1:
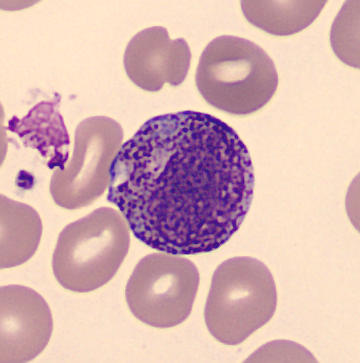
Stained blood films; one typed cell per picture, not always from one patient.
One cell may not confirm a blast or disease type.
Promyelocyte.
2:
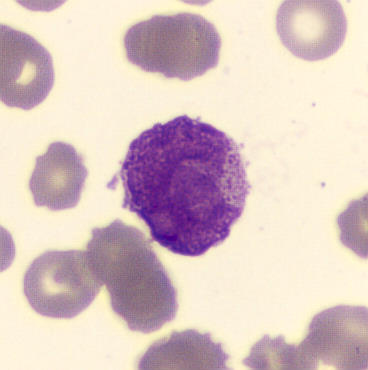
Acute promyelocytic leukemia (AML-M3) cell.